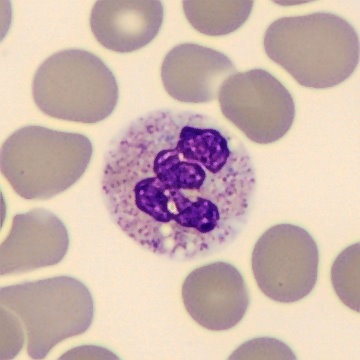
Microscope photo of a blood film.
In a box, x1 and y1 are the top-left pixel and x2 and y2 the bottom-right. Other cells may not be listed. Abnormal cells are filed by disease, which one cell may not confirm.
x1=97 y1=104 x2=258 y2=265: neutrophil